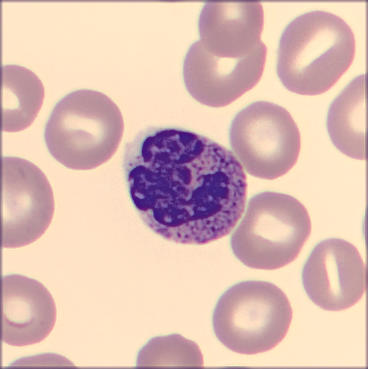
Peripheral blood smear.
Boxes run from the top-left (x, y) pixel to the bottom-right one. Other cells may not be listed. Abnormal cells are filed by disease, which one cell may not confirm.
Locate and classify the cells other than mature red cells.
Neutrophil: (123, 124) to (248, 247)